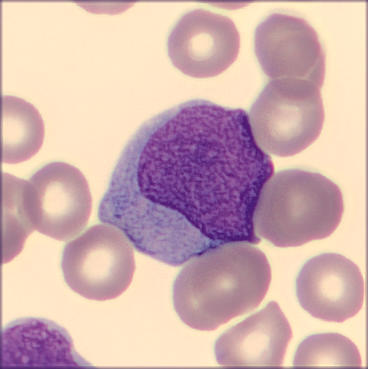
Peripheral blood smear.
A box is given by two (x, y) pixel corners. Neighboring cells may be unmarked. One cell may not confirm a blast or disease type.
Myeloblast: (98, 97)-(274, 267)